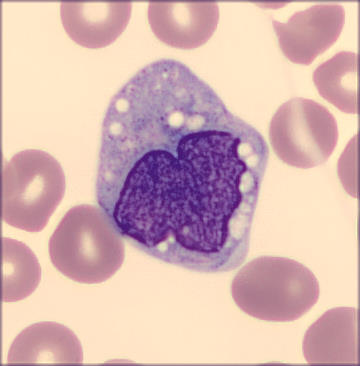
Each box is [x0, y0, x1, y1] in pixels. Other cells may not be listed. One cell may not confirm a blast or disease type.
Blood smear, cell morphology.
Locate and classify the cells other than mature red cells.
Monocyte: [92, 56, 265, 276]